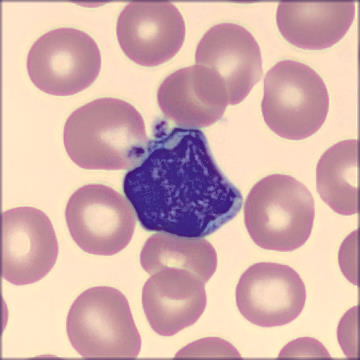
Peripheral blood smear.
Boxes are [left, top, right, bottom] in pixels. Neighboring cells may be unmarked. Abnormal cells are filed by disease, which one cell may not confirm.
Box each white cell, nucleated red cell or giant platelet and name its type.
Chronic lymphocytic leukemia cell: [122, 119, 242, 239]